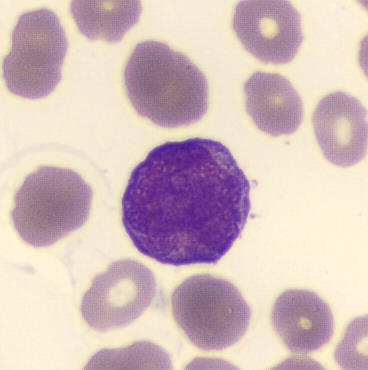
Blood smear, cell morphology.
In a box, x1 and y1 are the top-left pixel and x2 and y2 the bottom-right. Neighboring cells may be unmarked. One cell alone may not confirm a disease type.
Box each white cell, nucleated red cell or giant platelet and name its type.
Acute promyelocytic leukemia (AML-M3) cell: x1=119 y1=134 x2=254 y2=269